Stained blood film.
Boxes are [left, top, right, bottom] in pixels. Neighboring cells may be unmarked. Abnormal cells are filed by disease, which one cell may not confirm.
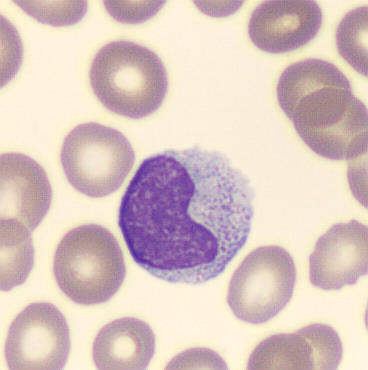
[115, 141, 258, 288]: large granular lymphocyte